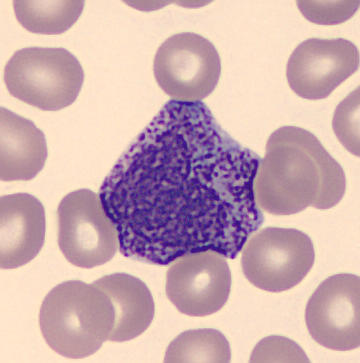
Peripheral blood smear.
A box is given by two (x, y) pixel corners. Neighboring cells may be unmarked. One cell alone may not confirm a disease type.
Promyelocyte: (97, 98)-(263, 269)